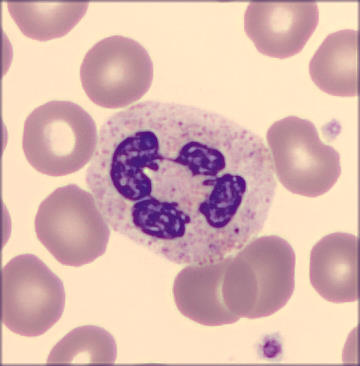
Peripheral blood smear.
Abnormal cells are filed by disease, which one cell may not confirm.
Classified as a neutrophil.